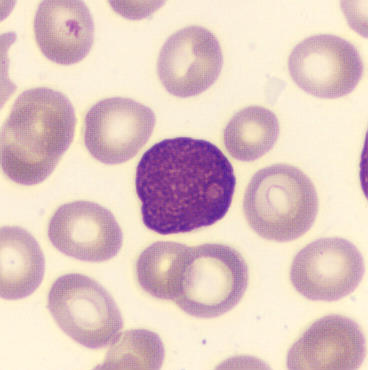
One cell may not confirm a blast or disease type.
Blood smear, cell morphology.
Lymphoblast.